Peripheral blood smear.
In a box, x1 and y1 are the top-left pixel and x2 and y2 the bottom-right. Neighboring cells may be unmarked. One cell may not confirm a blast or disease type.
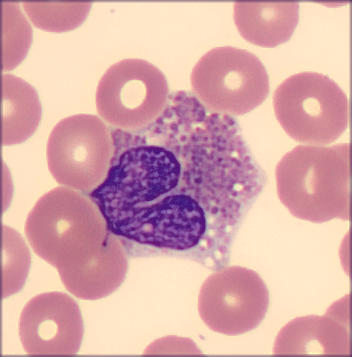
Eosinophil: x1=89 y1=90 x2=265 y2=272